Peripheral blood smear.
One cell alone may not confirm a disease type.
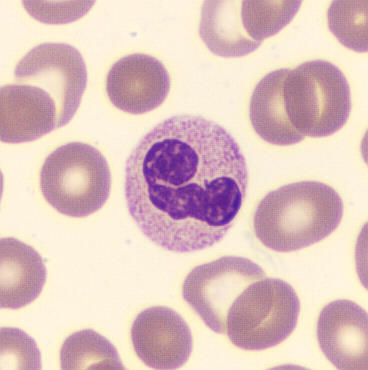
Neutrophil.